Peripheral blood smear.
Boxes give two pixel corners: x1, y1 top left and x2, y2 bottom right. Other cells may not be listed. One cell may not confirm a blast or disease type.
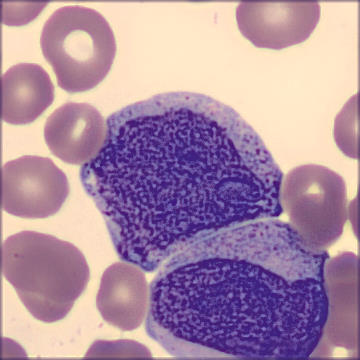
x1=83 y1=89 x2=284 y2=308: acute promyelocytic leukemia (AML-M3) cell
x1=115 y1=249 x2=338 y2=360: acute promyelocytic leukemia (AML-M3) cell